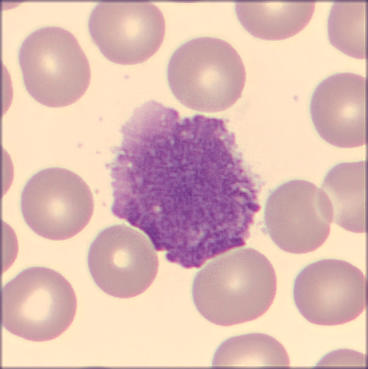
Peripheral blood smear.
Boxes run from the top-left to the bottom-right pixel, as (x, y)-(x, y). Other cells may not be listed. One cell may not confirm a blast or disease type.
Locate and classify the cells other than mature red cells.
Lysed cell: (107, 105)-(259, 269)